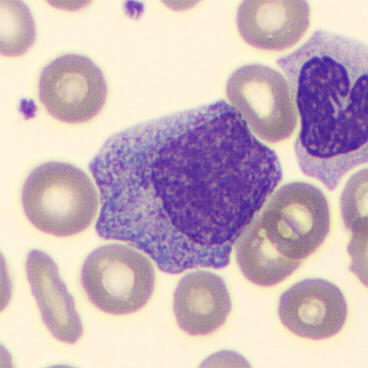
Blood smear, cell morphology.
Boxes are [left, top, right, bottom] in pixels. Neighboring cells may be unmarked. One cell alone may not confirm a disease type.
Promyelocyte: [85, 98, 285, 276]